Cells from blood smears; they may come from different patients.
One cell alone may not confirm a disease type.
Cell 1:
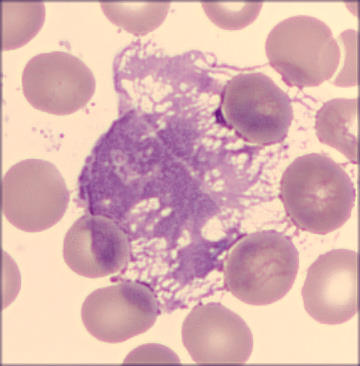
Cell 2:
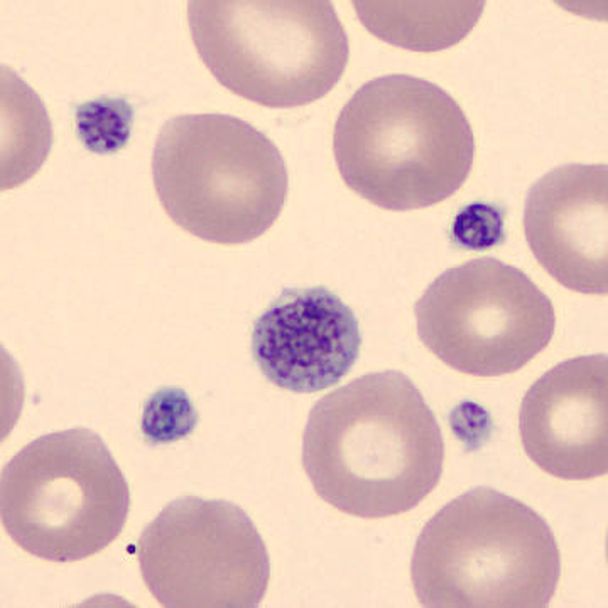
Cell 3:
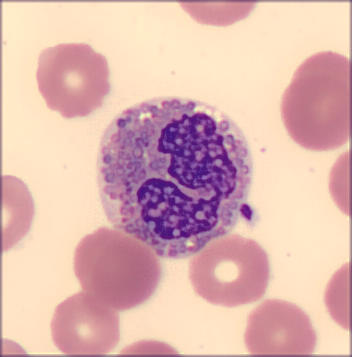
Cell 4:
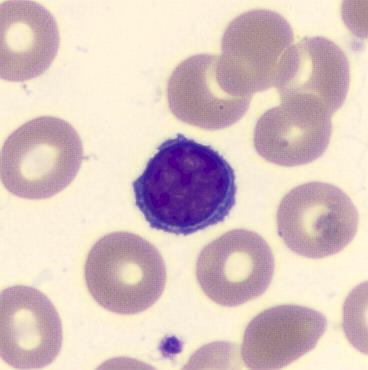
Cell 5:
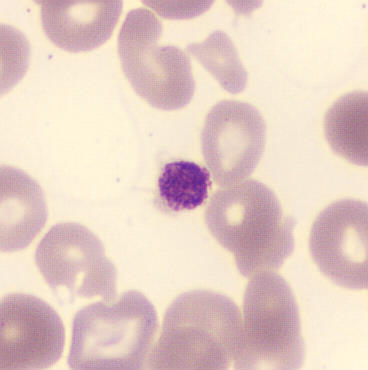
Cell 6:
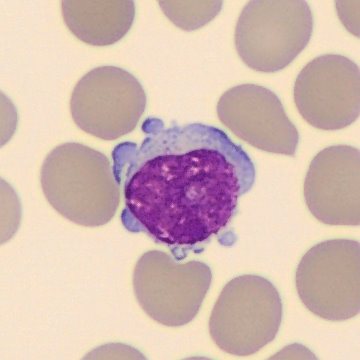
Cell 1: lysed cell
Cell 2: giant platelet
Cell 3: eosinophil
Cell 4: lymphocyte
Cell 5: giant platelet
Cell 6: chronic lymphocytic leukemia cell